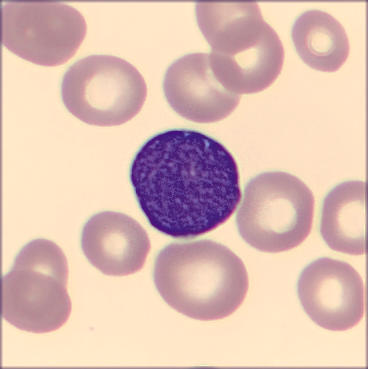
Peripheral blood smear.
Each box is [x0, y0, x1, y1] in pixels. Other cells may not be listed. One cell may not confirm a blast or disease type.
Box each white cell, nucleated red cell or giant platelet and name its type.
Lymphoblast: [128, 126, 242, 239]